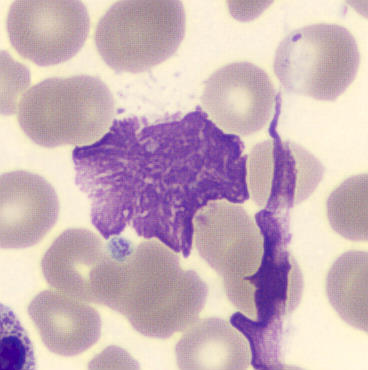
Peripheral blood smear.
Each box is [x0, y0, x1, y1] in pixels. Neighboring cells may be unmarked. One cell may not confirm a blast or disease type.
Lysed cell: [75, 108, 247, 256]